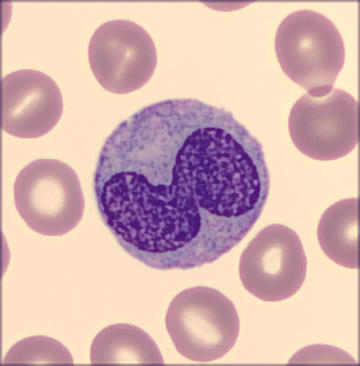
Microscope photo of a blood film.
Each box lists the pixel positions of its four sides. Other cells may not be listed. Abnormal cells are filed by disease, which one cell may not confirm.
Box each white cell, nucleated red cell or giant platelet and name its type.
Monocyte: left=90, top=96, right=272, bottom=273